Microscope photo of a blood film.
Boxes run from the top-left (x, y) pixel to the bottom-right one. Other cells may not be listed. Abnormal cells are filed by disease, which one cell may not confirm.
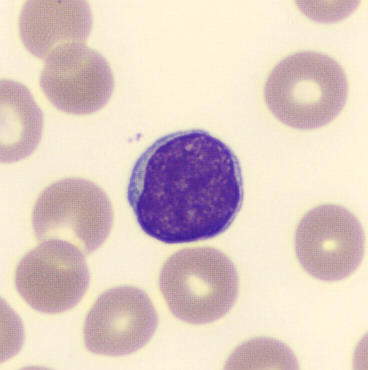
(126, 126) to (246, 245): marginal zone lymphoma cell